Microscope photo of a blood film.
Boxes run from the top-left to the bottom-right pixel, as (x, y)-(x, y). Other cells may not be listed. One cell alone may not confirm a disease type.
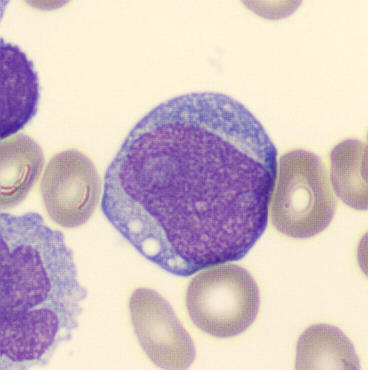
Monoblast: (98, 87)-(281, 279)